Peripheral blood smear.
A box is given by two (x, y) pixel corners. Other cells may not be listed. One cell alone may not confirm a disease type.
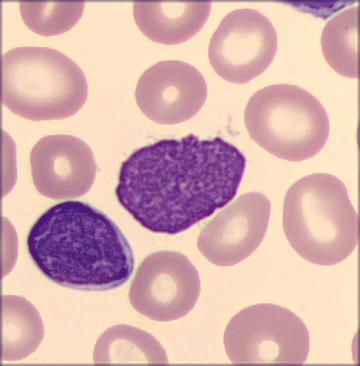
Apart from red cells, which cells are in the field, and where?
Chronic lymphocytic leukemia cell: (25, 199)-(131, 291)
Lysed cell: (121, 122)-(256, 233)